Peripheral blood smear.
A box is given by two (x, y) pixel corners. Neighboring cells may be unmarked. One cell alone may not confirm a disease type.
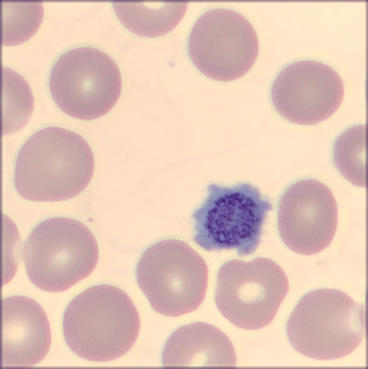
Giant platelet: (188, 180)-(270, 256)